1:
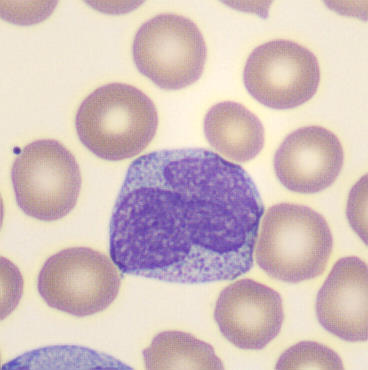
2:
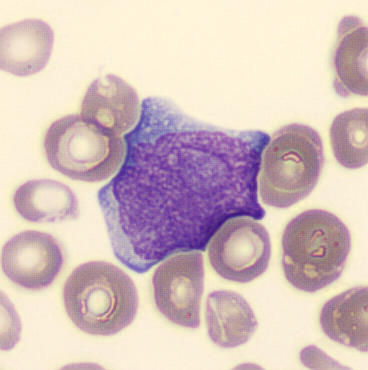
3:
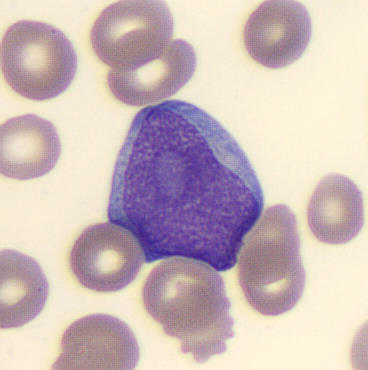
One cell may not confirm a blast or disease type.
Separate pictures from peripheral blood smears.
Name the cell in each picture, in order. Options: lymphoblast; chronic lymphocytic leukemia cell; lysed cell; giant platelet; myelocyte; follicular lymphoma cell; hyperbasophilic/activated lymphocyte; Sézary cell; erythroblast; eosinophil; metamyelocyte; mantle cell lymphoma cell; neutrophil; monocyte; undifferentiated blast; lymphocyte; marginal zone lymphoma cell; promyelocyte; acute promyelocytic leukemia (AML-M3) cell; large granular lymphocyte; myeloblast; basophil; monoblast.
1: monocyte
2: undifferentiated blast
3: myeloblast